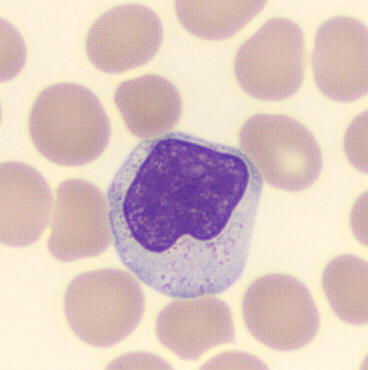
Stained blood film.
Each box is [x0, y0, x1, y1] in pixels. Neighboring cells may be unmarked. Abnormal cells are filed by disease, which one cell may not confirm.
[103, 127, 264, 299]: large granular lymphocyte